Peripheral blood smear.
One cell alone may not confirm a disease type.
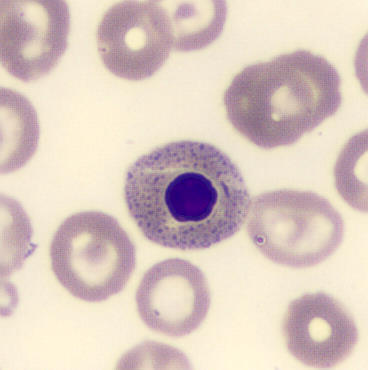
Erythroblast.